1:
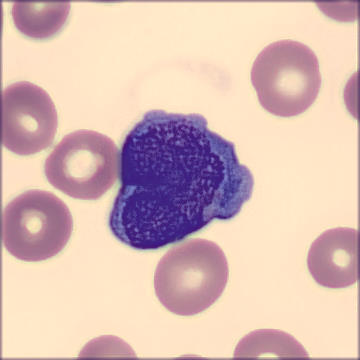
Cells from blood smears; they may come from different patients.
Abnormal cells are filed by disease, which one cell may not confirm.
Acute promyelocytic leukemia (AML-M3) cell.
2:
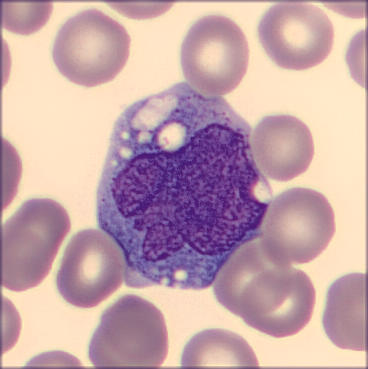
Monocyte.